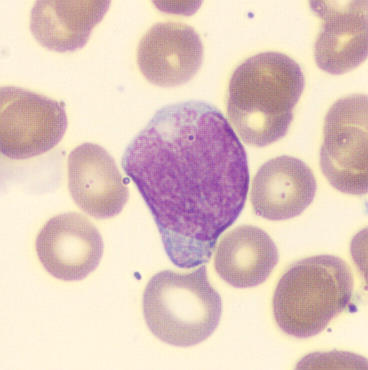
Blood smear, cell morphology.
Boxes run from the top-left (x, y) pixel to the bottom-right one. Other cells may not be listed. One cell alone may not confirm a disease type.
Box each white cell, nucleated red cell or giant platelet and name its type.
Acute promyelocytic leukemia (AML-M3) cell: (119, 98) to (255, 271)